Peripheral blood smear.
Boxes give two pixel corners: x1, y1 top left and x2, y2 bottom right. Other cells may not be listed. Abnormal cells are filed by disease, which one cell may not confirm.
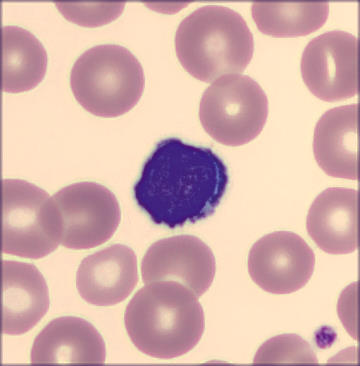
Lymphocyte: x1=132 y1=133 x2=230 y2=228